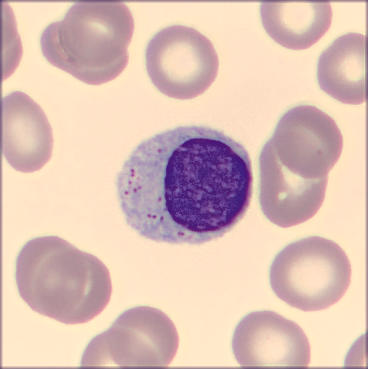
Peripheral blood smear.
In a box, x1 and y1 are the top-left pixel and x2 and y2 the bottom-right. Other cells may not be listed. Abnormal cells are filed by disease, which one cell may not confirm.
Large granular lymphocyte: x1=115 y1=123 x2=253 y2=247